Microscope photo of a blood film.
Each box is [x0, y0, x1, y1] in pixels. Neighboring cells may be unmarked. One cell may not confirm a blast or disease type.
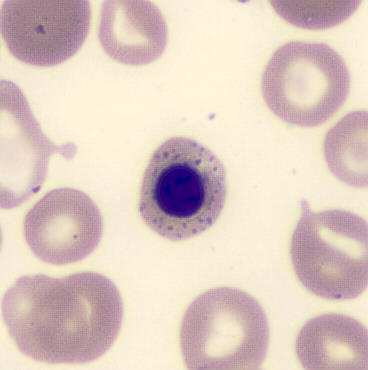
Erythroblast: [137, 136, 228, 241]